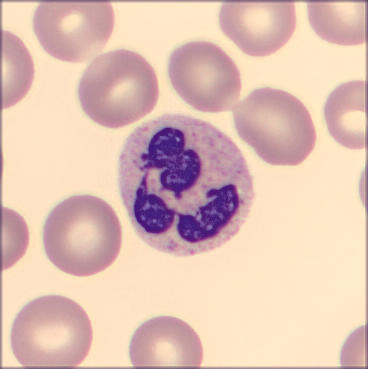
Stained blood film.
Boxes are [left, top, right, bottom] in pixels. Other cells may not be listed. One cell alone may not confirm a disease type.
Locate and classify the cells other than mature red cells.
Neutrophil: [116, 113, 254, 259]